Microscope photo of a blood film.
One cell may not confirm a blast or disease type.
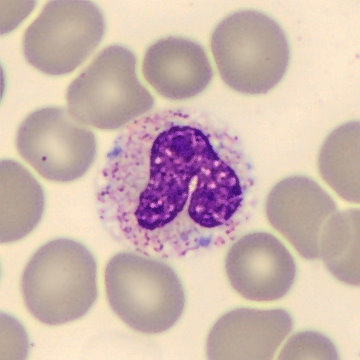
Classified as a neutrophil.